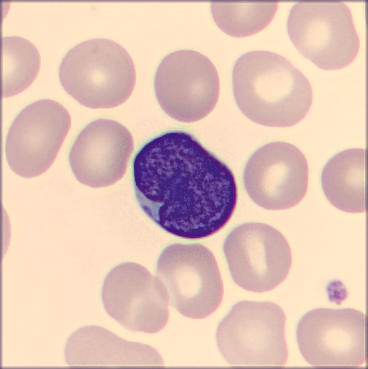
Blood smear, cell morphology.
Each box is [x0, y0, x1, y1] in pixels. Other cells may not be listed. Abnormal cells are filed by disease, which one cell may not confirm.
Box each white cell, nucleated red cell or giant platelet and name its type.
Sézary cell: [131, 128, 238, 240]